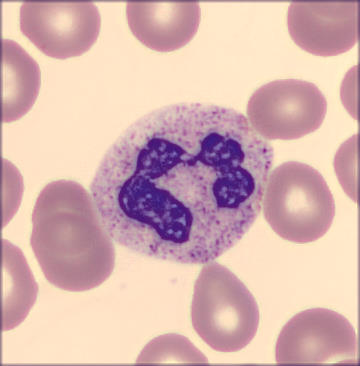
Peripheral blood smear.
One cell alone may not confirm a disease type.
Neutrophil.